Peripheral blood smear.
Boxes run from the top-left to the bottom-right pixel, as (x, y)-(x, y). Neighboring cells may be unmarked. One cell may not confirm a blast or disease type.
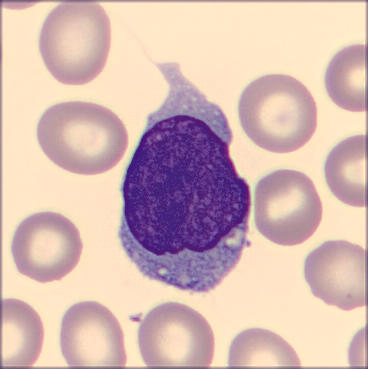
Sézary cell: (115, 80)-(253, 295)